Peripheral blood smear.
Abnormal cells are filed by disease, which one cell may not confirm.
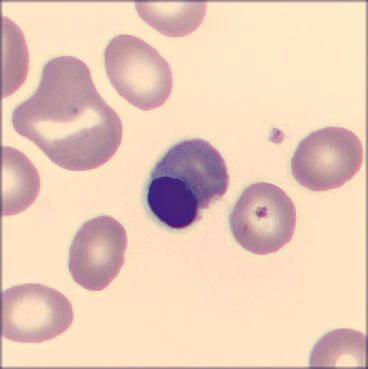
This is an erythroblast.